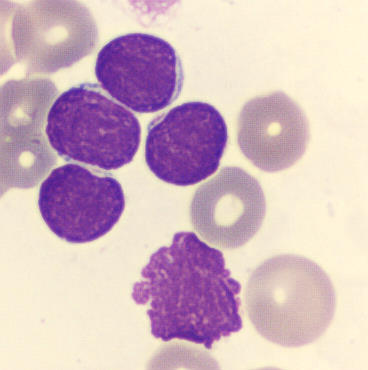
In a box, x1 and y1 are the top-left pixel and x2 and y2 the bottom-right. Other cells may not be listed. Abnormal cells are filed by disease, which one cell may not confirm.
Blood smear, cell morphology.
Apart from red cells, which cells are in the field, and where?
5 cells are marked: follicular lymphoma cell (4) and lysed cell (1).
Follicular lymphoma cell: x1=35 y1=163 x2=125 y2=244
Follicular lymphoma cell: x1=47 y1=80 x2=140 y2=170
Follicular lymphoma cell: x1=93 y1=32 x2=182 y2=112
Lysed cell: x1=134 y1=227 x2=241 y2=352
Follicular lymphoma cell: x1=140 y1=94 x2=232 y2=191